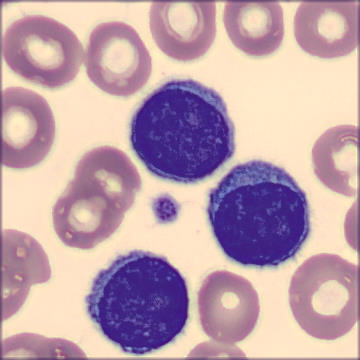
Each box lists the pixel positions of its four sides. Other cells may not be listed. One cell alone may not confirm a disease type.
Stained blood film.
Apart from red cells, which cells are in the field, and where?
Lymphocyte: left=85, top=246, right=191, bottom=356
Lymphocyte: left=128, top=81, right=237, bottom=189
Lymphocyte: left=207, top=156, right=314, bottom=269
3 cells are marked: lymphocyte (3).